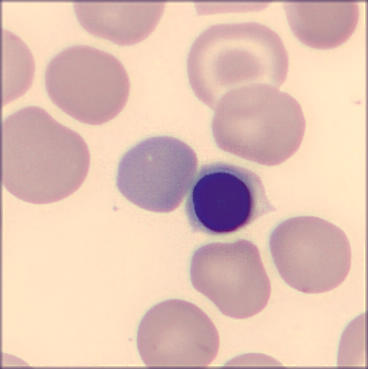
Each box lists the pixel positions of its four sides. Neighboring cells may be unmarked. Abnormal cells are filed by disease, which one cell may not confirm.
Blood smear, cell morphology.
Erythroblast: left=185, top=160, right=270, bottom=234